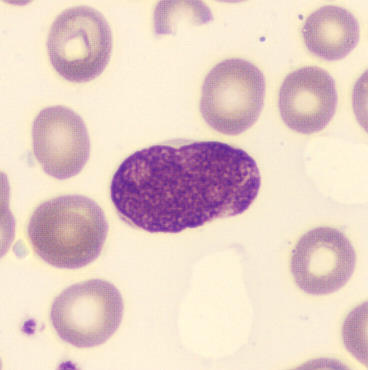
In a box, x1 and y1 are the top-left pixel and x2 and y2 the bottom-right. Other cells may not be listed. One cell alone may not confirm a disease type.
Peripheral blood smear.
Lymphoblast: x1=107 y1=135 x2=264 y2=236